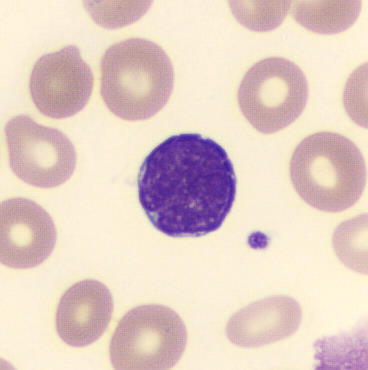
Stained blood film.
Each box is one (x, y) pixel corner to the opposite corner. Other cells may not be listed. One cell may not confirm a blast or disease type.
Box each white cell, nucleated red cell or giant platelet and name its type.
Mantle cell lymphoma cell: (135, 129) to (239, 240)